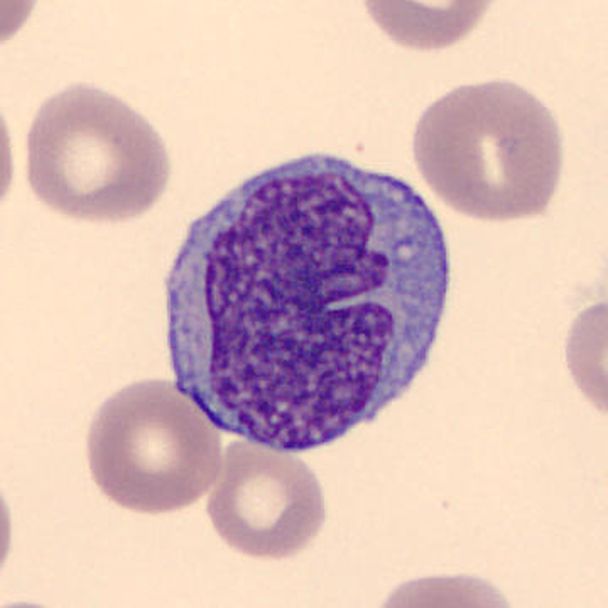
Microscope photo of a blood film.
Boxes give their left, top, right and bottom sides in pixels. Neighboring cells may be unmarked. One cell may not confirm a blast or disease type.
Monoblast: left=162, top=147, right=455, bottom=455